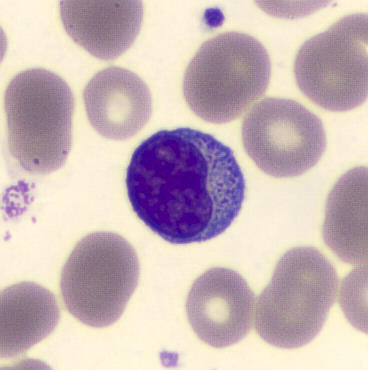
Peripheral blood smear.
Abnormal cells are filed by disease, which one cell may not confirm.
The cell is a lymphocyte.